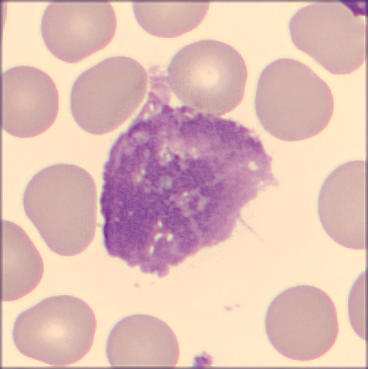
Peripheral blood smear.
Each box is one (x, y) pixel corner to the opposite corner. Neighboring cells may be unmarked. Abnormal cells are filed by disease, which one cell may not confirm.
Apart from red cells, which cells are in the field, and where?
Lysed cell: (98, 100) to (272, 279)